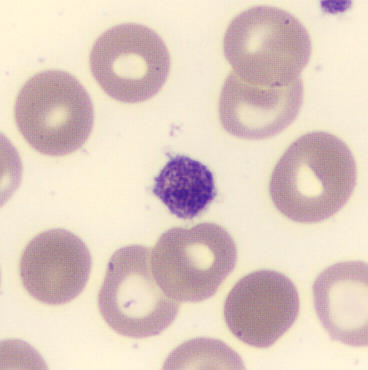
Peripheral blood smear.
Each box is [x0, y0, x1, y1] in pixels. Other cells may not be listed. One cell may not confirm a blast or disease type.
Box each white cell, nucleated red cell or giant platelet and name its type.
Giant platelet: [141, 154, 221, 219]